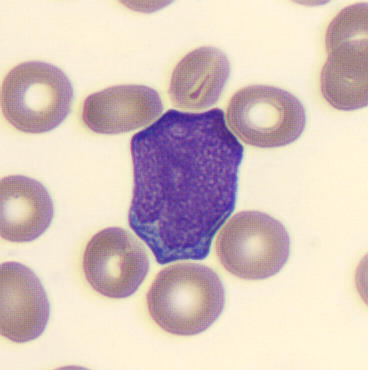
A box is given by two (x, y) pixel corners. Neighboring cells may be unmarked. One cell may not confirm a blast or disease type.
Stained blood film.
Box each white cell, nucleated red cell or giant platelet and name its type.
Myeloblast: (123, 103)-(248, 268)